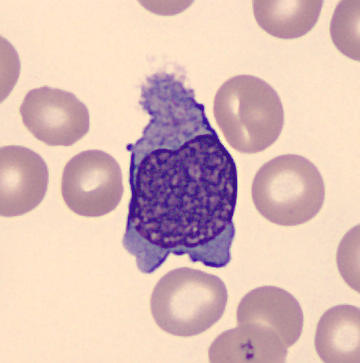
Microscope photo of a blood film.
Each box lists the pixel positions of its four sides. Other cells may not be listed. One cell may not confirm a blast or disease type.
Hyperbasophilic/activated lymphocyte: left=123, top=67, right=239, bottom=277